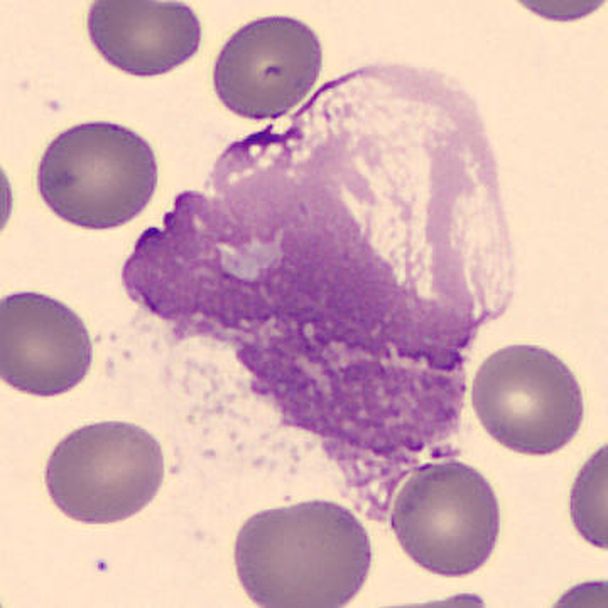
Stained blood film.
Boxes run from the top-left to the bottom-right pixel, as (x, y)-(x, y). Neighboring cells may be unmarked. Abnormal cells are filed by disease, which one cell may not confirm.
Lysed cell: (130, 62)-(507, 510)